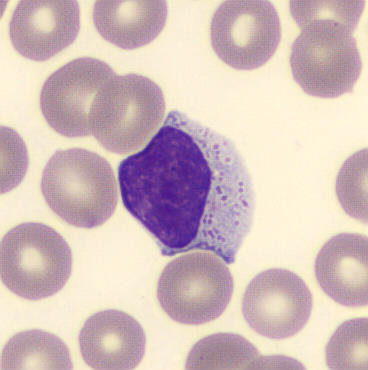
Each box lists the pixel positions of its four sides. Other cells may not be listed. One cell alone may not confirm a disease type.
Stained blood film.
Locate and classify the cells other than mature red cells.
Large granular lymphocyte: left=116, top=109, right=257, bottom=268